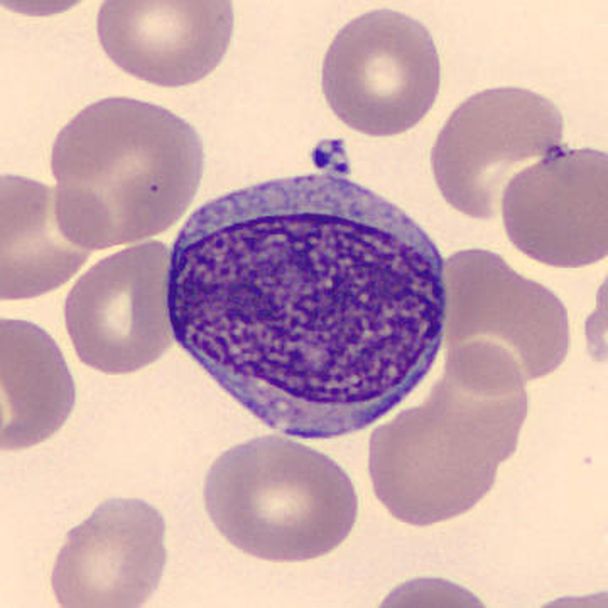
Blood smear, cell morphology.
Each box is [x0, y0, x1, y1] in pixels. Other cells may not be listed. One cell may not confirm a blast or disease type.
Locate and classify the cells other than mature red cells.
Monoblast: [160, 172, 447, 436]